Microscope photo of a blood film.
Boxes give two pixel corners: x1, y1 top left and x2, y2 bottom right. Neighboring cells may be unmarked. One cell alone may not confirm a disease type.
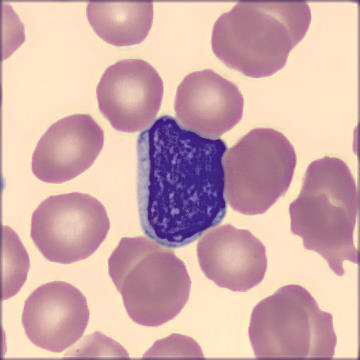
Chronic lymphocytic leukemia cell: x1=133 y1=115 x2=228 y2=249